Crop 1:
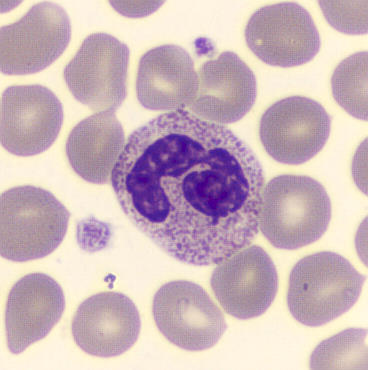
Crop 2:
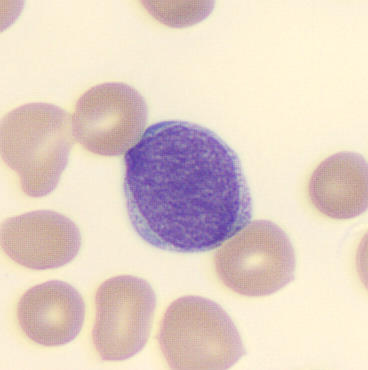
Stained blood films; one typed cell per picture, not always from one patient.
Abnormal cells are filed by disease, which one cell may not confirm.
Crop 1: neutrophil
Crop 2: myeloblast